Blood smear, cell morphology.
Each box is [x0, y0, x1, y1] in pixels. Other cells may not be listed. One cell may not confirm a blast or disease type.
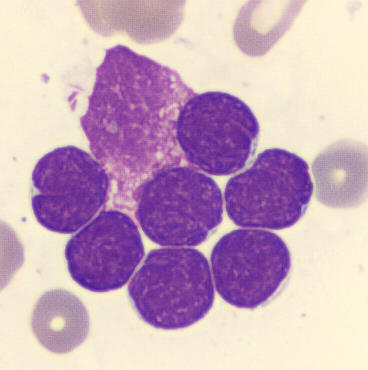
Follicular lymphoma cell: [28, 142, 110, 234]
Lysed cell: [69, 46, 163, 162]
Follicular lymphoma cell: [175, 89, 262, 174]
Follicular lymphoma cell: [208, 226, 294, 310]
Follicular lymphoma cell: [224, 145, 314, 231]
5 cells are marked: follicular lymphoma cell (4) and lysed cell (1).